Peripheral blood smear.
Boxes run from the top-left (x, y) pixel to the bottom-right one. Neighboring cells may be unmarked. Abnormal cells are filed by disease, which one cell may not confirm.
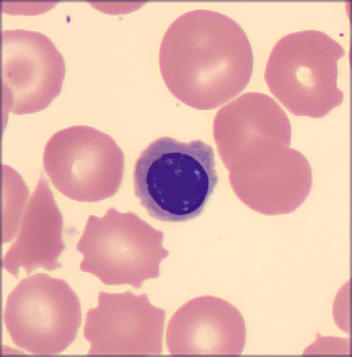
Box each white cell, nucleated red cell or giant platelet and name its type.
Erythroblast: (130, 134) to (218, 222)